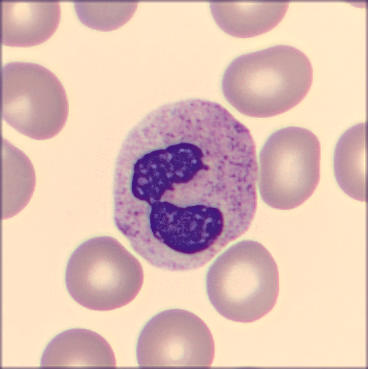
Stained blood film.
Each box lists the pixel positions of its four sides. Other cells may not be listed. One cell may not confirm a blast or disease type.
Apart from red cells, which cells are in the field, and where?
Neutrophil: left=111, top=99, right=259, bottom=273